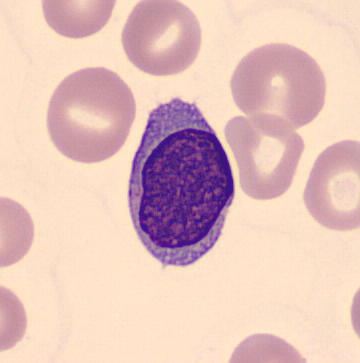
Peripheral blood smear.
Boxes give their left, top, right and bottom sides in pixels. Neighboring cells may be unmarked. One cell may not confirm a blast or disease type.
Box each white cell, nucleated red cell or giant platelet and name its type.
Marginal zone lymphoma cell: left=125, top=100, right=236, bottom=267